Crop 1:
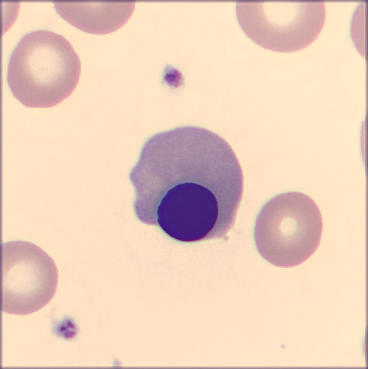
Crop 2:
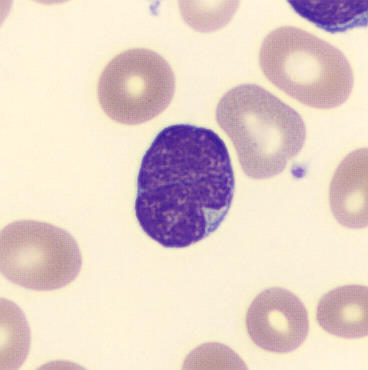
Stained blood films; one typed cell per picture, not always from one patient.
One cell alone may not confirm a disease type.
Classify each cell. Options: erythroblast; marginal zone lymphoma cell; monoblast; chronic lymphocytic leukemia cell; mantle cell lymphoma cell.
Crop 1: erythroblast
Crop 2: mantle cell lymphoma cell